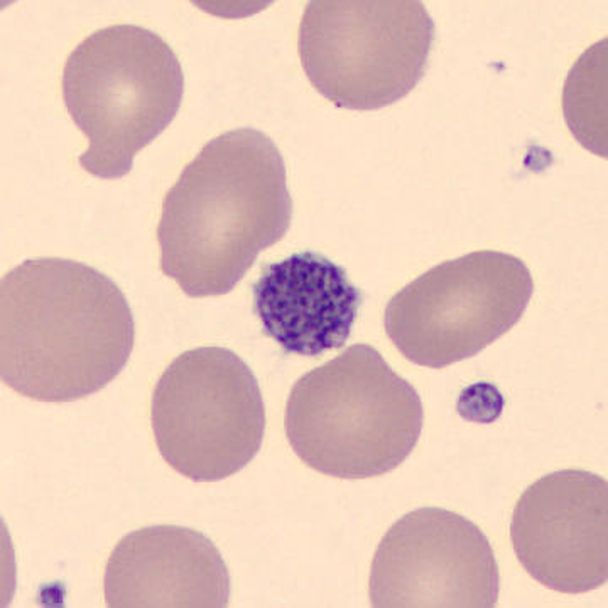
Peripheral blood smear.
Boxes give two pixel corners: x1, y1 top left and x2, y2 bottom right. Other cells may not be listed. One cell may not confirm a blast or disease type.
Giant platelet: x1=250 y1=255 x2=361 y2=356